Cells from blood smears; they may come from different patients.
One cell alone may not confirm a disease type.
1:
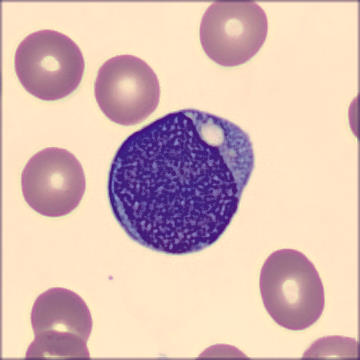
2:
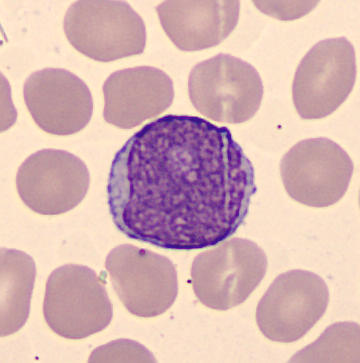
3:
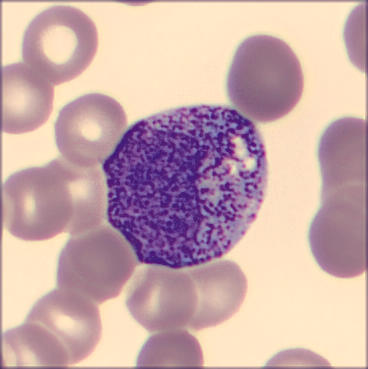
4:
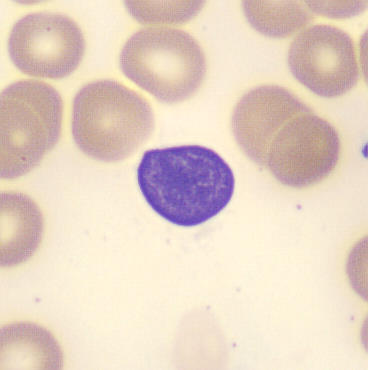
1: acute promyelocytic leukemia (AML-M3) cell
2: mantle cell lymphoma cell
3: promyelocyte
4: lysed cell